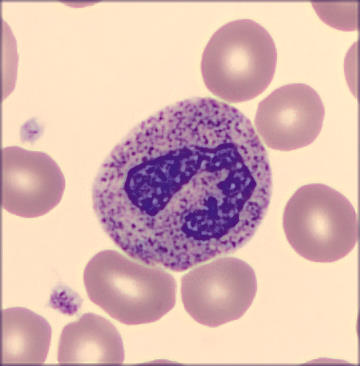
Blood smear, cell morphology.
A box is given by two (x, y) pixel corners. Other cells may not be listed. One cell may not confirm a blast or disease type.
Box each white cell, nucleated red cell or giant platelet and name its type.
Neutrophil: (89, 95)-(274, 274)